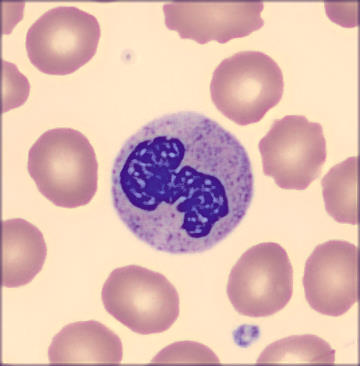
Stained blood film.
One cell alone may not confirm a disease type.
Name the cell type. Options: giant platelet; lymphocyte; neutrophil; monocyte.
This is a neutrophil.